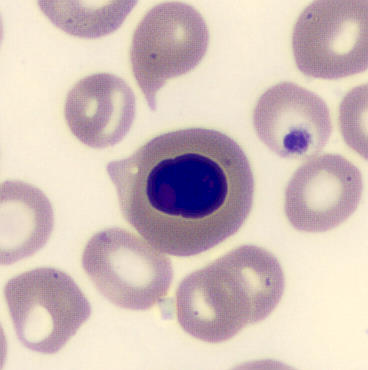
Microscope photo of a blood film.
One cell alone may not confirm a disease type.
Cell type: erythroblast.